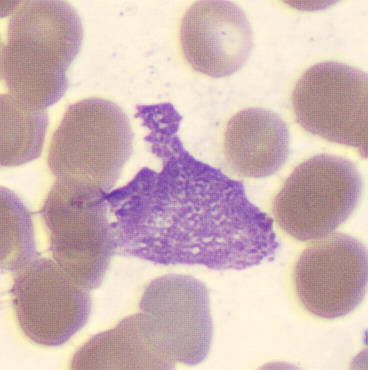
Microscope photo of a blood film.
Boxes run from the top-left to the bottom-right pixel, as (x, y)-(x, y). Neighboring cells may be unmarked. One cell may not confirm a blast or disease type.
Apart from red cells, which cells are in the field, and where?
Lysed cell: (109, 151)-(278, 274)